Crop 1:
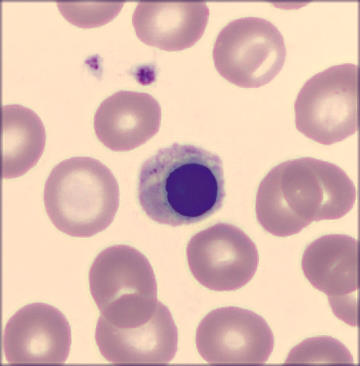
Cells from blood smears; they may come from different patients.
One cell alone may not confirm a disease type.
Erythroblast.
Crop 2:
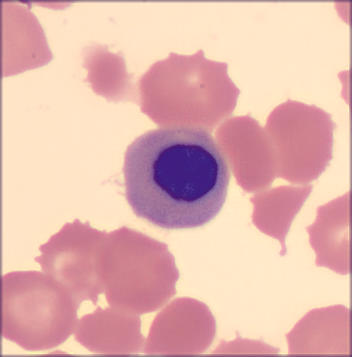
Erythroblast.
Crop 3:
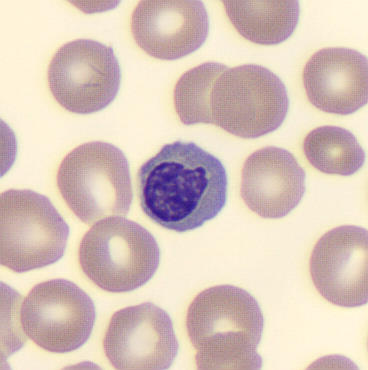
Erythroblast.